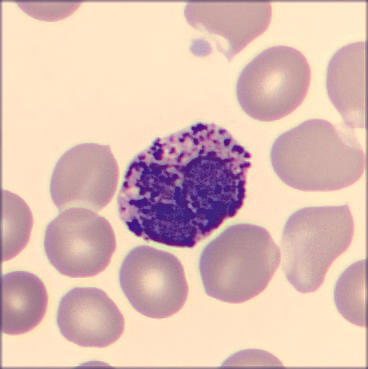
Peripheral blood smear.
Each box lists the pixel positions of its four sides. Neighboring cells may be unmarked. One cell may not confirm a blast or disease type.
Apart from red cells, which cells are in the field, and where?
Basophil: left=118, top=118, right=250, bottom=251